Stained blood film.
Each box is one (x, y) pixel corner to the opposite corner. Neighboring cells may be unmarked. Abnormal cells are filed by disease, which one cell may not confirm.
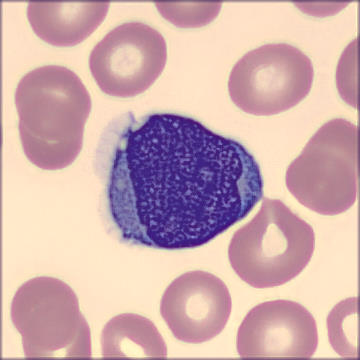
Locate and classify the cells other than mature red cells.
Myeloblast: (94, 109) to (262, 254)